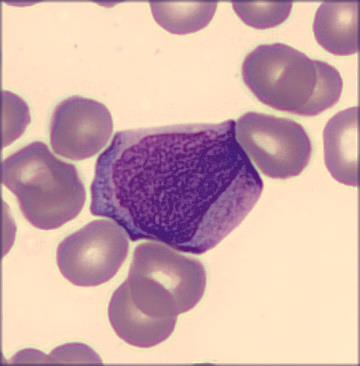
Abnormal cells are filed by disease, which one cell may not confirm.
Stained blood film.
This is an acute promyelocytic leukemia (AML-M3) cell.